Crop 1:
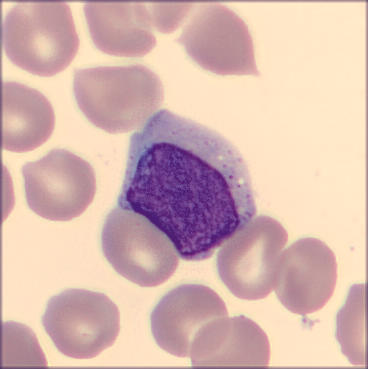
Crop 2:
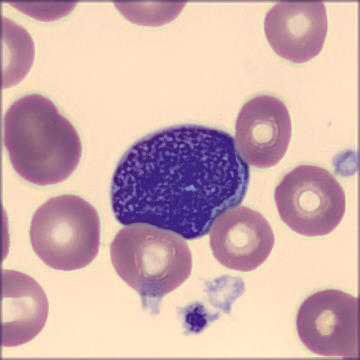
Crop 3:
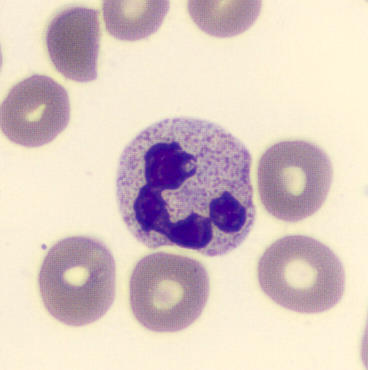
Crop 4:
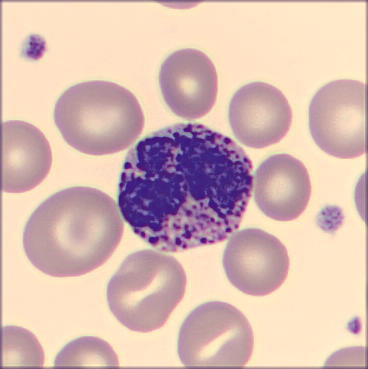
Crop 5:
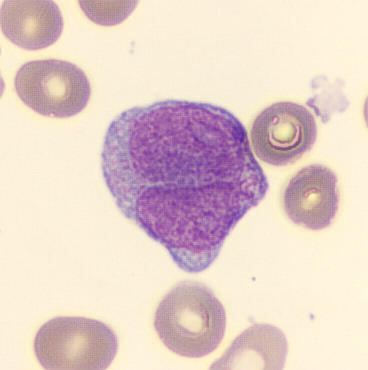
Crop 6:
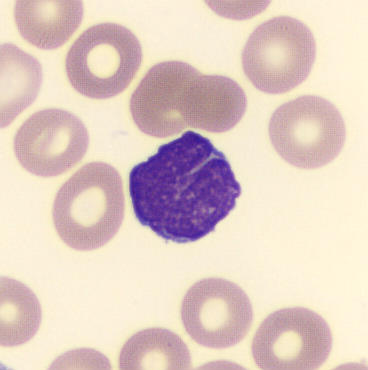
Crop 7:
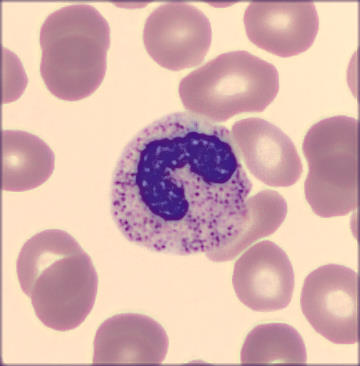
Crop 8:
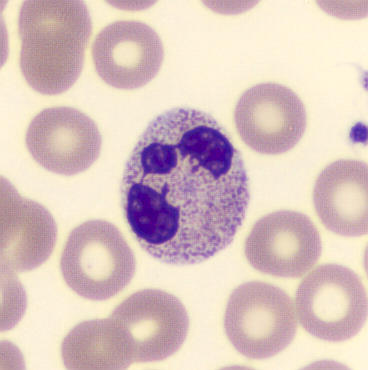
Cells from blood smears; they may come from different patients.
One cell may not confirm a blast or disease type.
Crop 1: large granular lymphocyte
Crop 2: undifferentiated blast
Crop 3: neutrophil
Crop 4: basophil
Crop 5: acute promyelocytic leukemia (AML-M3) cell
Crop 6: mantle cell lymphoma cell
Crop 7: neutrophil
Crop 8: neutrophil